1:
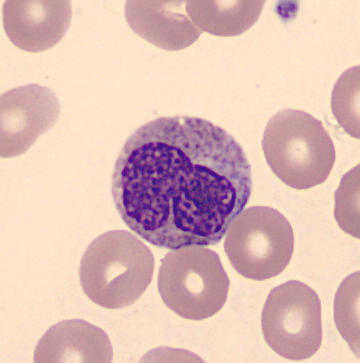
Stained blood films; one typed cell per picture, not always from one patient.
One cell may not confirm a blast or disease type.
Metamyelocyte.
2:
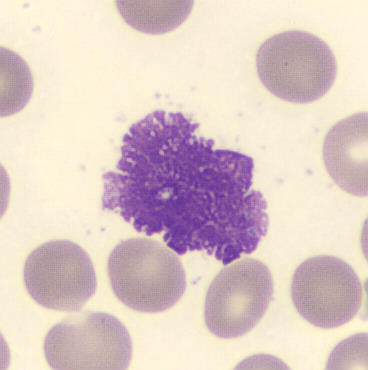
Lysed cell.
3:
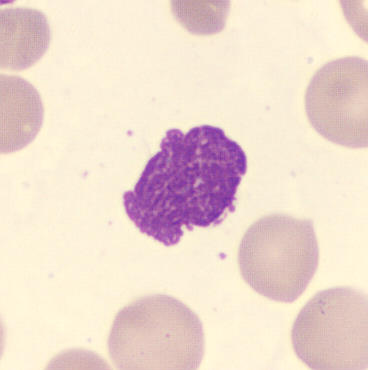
Lysed cell.
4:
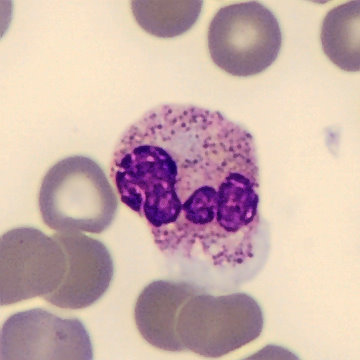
Neutrophil.
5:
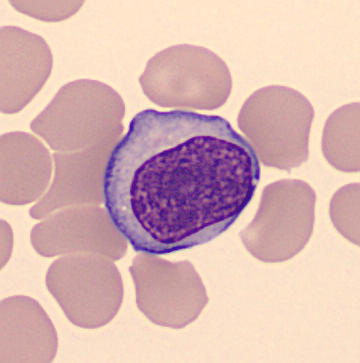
Hyperbasophilic/activated lymphocyte.
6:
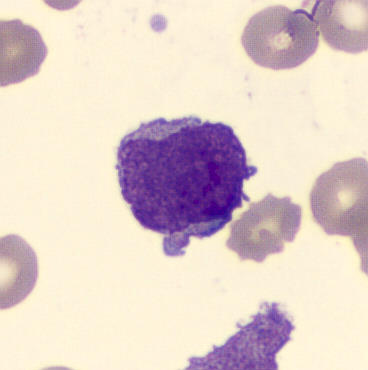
Acute promyelocytic leukemia (AML-M3) cell.